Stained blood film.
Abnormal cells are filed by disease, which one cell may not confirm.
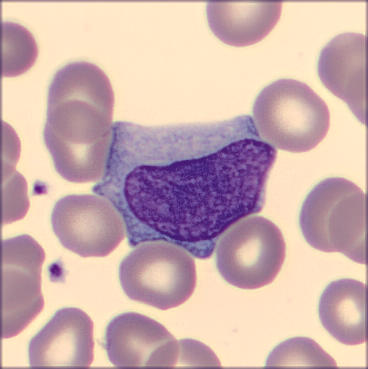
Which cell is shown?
This is a hyperbasophilic/activated lymphocyte.